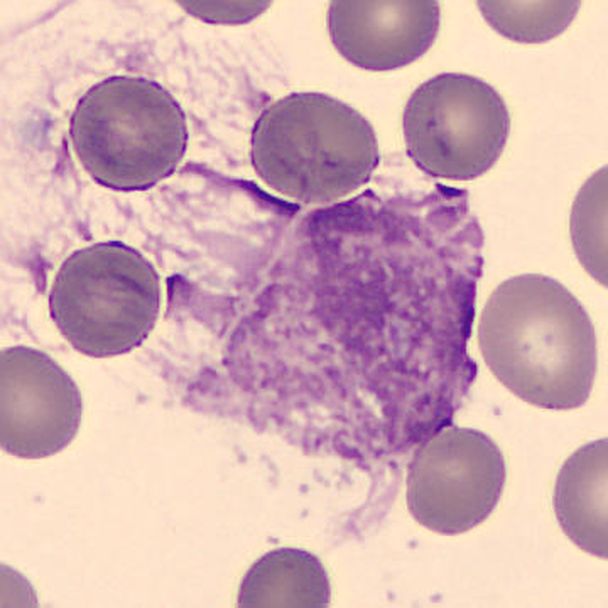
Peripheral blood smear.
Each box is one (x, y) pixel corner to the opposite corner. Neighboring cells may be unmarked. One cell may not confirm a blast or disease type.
Lysed cell: (123, 161) to (463, 529)